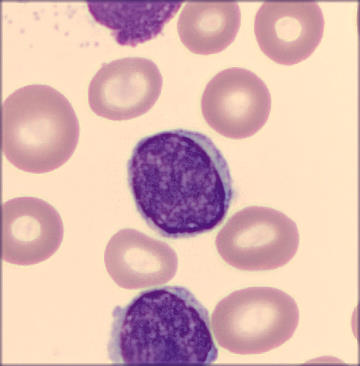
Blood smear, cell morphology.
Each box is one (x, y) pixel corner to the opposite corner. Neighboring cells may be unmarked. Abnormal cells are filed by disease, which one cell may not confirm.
(102, 284) to (223, 357): chronic lymphocytic leukemia cell
(126, 127) to (236, 238): chronic lymphocytic leukemia cell